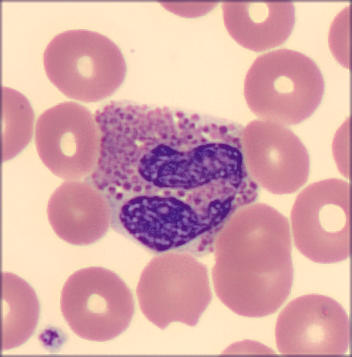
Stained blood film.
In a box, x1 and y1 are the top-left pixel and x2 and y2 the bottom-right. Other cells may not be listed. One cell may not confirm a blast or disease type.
Eosinophil: x1=92 y1=97 x2=256 y2=256